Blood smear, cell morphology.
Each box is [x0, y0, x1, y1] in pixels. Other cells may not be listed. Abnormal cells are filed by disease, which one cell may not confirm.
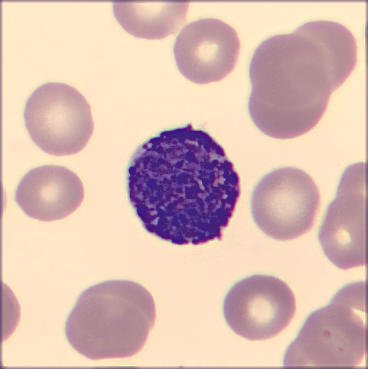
[124, 122, 241, 248]: basophil